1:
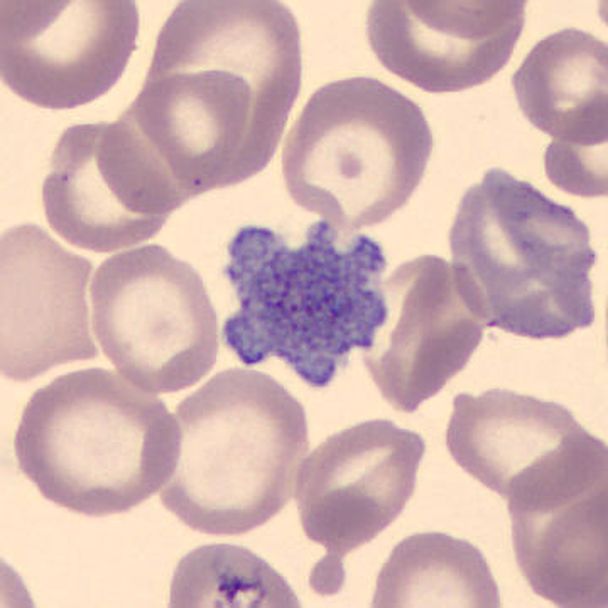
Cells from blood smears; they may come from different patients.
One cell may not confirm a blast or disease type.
Giant platelet.
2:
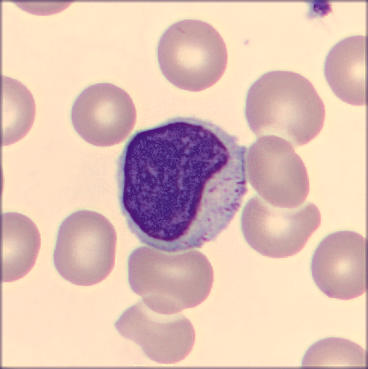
Large granular lymphocyte.
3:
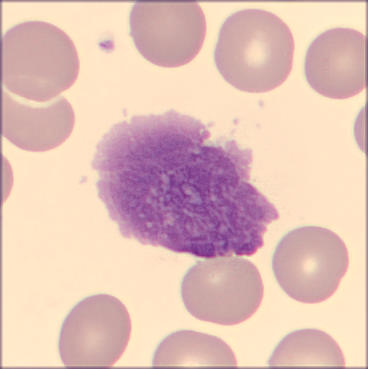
Lysed cell.
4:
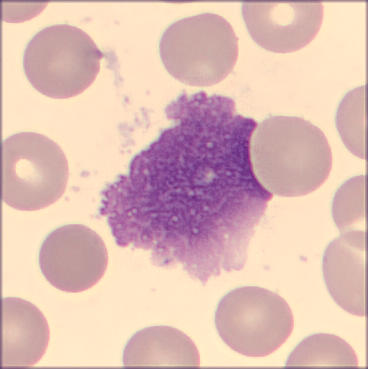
Lysed cell.
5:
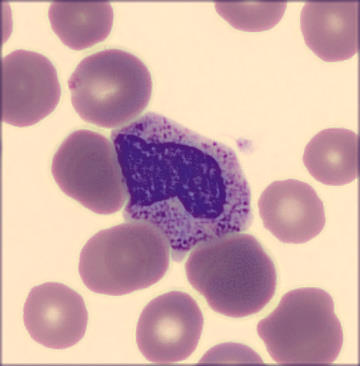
Metamyelocyte.
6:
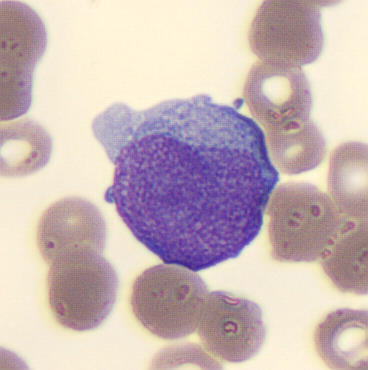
Undifferentiated blast.